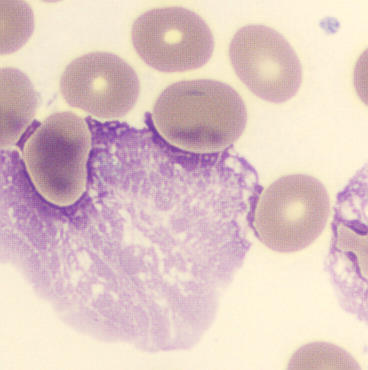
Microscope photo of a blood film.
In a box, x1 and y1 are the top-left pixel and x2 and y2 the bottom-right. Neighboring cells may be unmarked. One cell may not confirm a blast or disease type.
Lysed cell: x1=6 y1=112 x2=267 y2=355